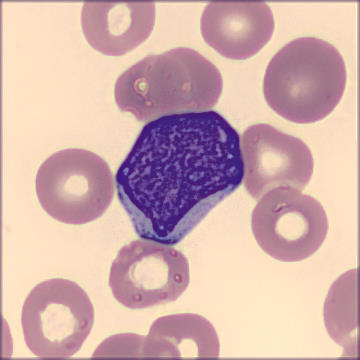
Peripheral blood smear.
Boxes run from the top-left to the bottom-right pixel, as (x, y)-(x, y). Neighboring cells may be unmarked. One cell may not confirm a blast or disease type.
Undifferentiated blast: (115, 108)-(244, 247)